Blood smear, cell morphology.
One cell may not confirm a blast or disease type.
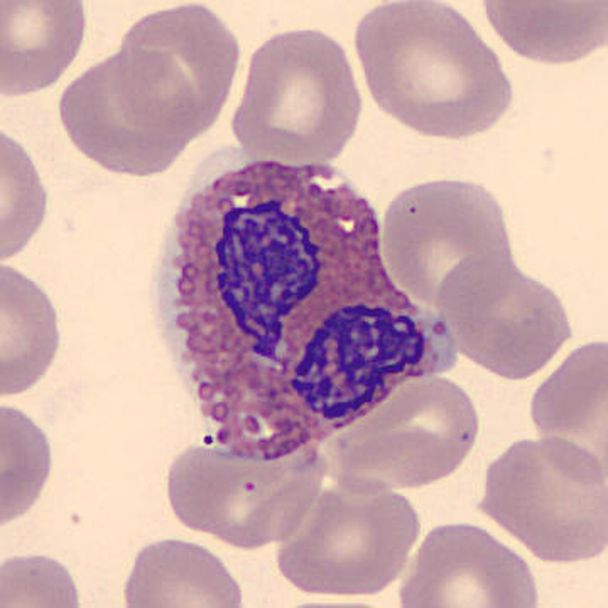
This is an eosinophil.